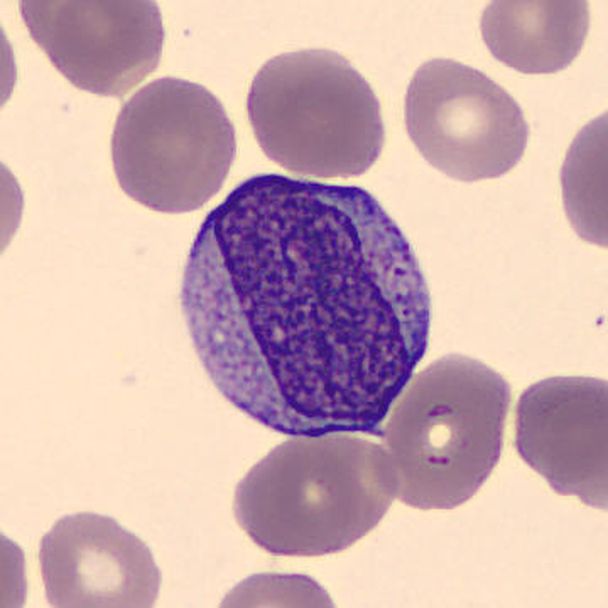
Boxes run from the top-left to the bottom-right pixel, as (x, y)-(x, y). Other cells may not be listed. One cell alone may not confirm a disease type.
Blood smear, cell morphology.
(178, 173)-(434, 438): myelocyte